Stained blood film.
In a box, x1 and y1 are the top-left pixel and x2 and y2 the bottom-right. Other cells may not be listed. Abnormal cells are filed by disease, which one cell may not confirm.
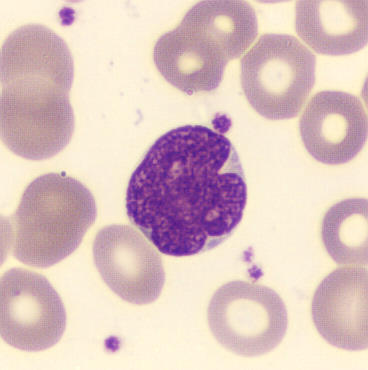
x1=123 y1=122 x2=250 y2=259: myeloblast